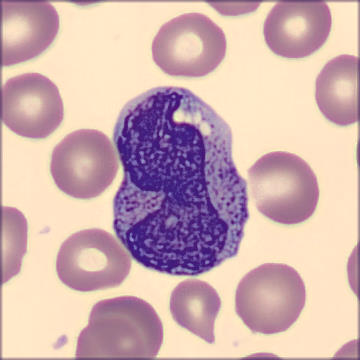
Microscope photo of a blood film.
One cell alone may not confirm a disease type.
Classified as an acute promyelocytic leukemia (AML-M3) cell.